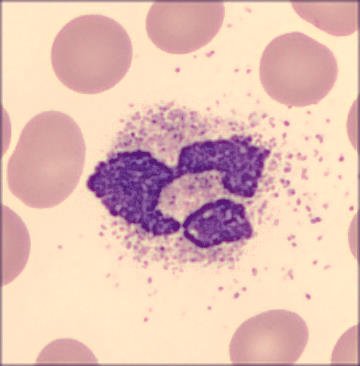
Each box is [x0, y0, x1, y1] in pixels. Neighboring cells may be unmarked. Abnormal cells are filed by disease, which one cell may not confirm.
Microscope photo of a blood film.
Lysed cell: [82, 100, 271, 275]